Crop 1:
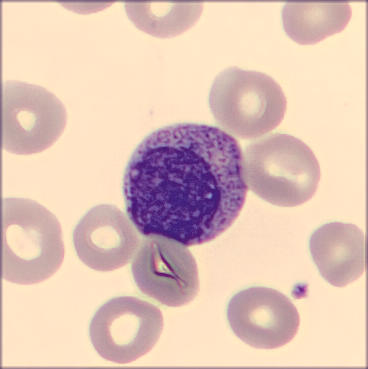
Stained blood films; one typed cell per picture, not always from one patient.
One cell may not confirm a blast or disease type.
Myelocyte.
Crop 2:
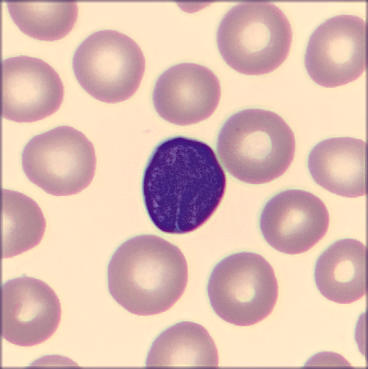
Follicular lymphoma cell.
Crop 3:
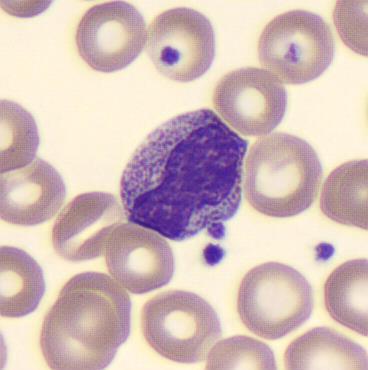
Metamyelocyte.
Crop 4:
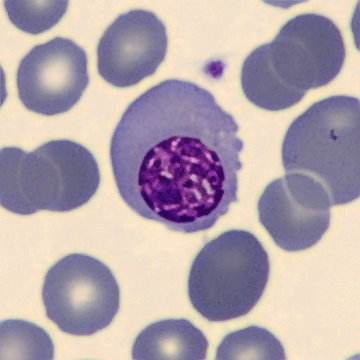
Erythroblast.